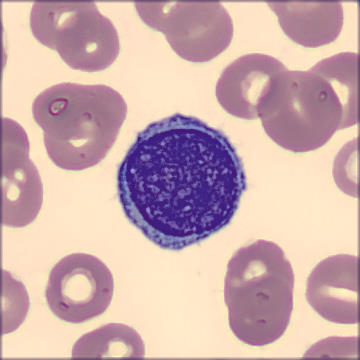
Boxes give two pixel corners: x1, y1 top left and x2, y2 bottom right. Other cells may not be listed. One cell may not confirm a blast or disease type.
Stained blood film.
x1=115 y1=112 x2=250 y2=253: mantle cell lymphoma cell